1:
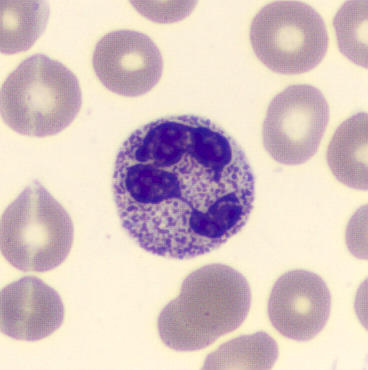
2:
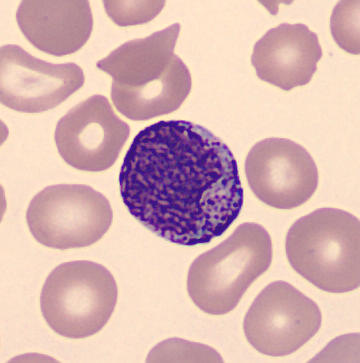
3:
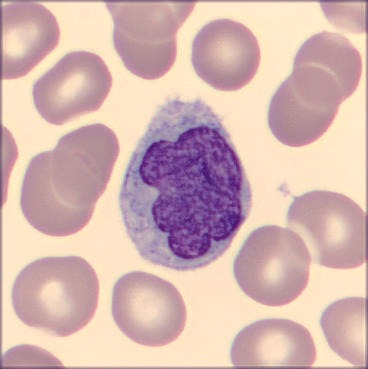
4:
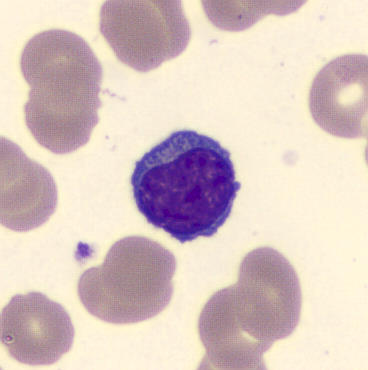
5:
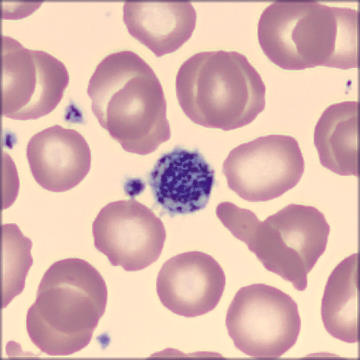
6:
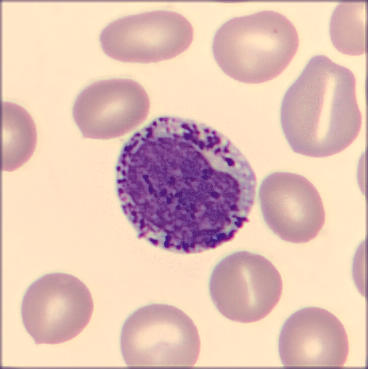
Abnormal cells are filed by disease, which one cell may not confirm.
Stained blood films; one typed cell per picture, not always from one patient.
1: neutrophil
2: myelocyte
3: monocyte
4: lymphocyte
5: giant platelet
6: basophil